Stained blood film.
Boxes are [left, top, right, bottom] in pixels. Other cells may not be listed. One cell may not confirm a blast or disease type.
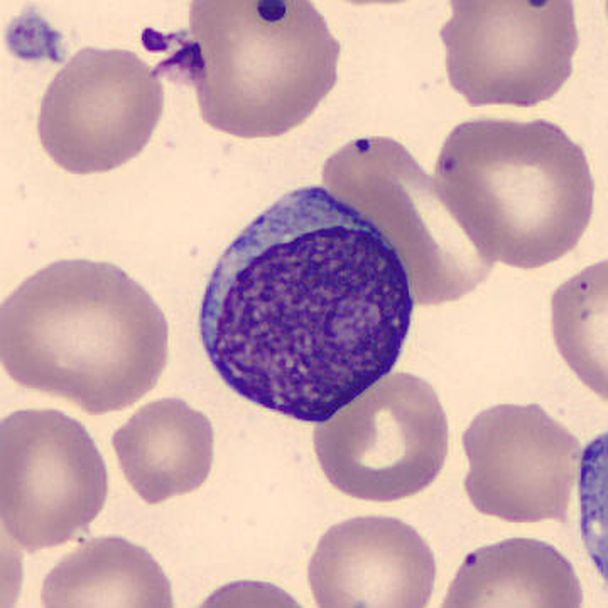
Myeloblast: [198, 185, 418, 425]